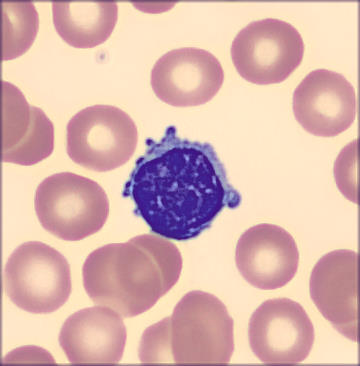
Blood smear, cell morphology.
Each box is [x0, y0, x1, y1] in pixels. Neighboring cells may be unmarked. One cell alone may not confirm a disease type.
[123, 126, 238, 241]: lymphocyte